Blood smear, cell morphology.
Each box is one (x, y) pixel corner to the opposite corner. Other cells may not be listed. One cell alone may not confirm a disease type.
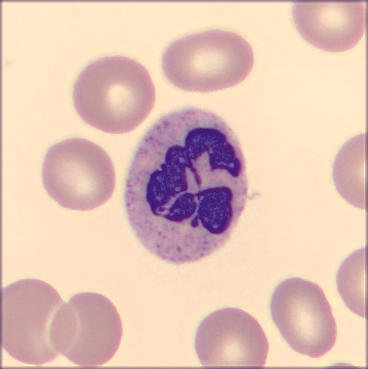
Neutrophil: (122, 107) to (250, 264)